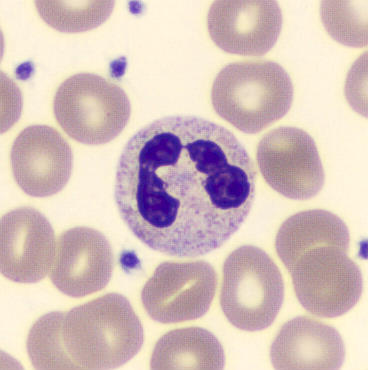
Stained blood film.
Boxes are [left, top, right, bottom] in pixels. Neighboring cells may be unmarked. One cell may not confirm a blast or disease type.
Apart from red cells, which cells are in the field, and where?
Neutrophil: [113, 113, 257, 260]